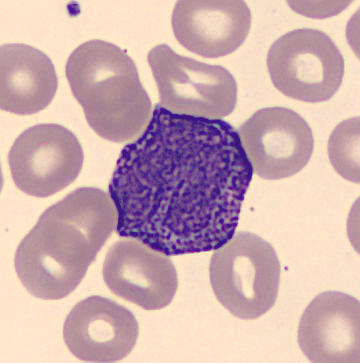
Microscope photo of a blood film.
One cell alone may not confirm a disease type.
Promyelocyte.